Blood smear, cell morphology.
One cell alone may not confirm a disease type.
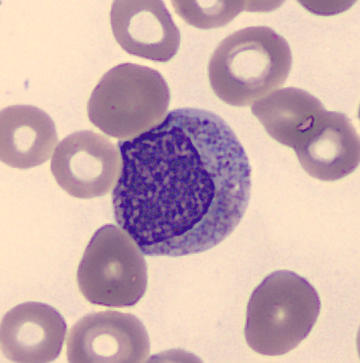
Cell type: myelocyte.